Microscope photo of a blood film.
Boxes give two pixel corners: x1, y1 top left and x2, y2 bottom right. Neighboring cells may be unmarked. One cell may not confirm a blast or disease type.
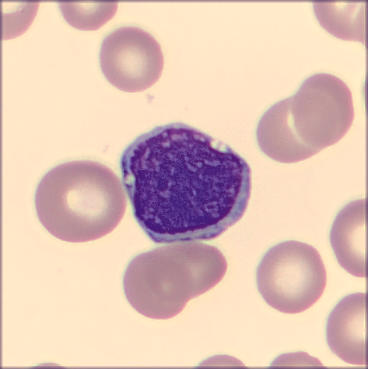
Lymphoblast: x1=120 y1=120 x2=253 y2=244